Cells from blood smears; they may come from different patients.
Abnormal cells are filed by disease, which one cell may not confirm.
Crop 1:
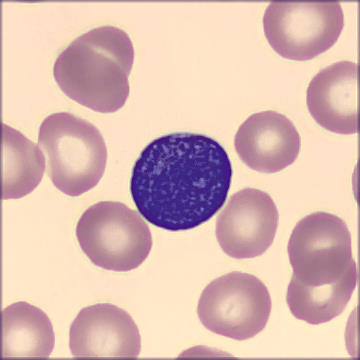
Undifferentiated blast.
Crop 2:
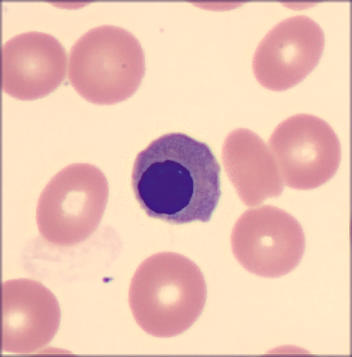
Erythroblast.